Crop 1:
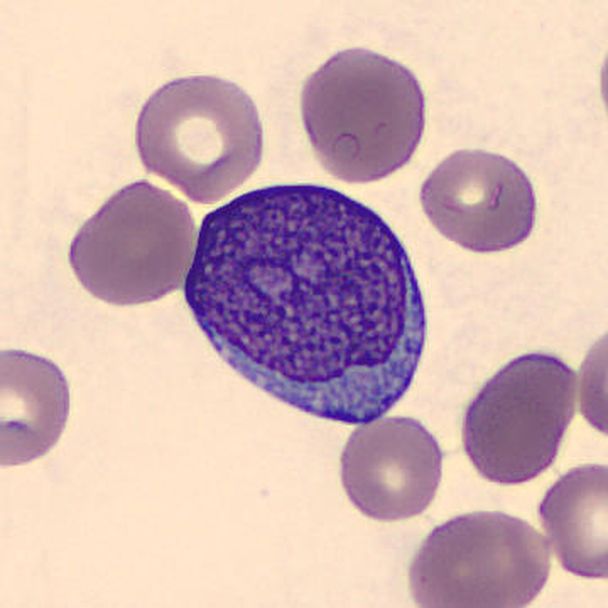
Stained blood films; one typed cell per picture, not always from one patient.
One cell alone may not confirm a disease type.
Myeloblast.
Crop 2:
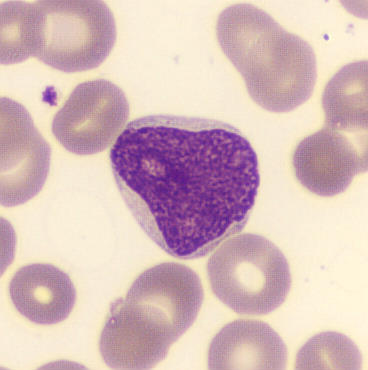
Myeloblast.